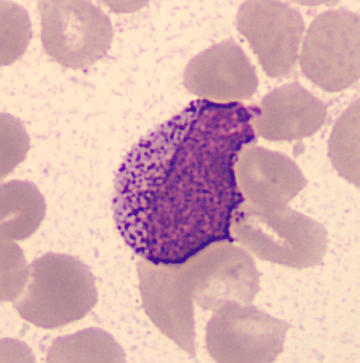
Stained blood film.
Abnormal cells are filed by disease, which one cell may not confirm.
This is a myelocyte.